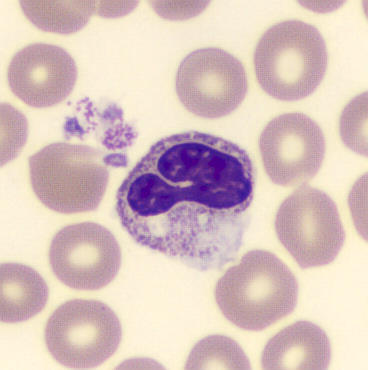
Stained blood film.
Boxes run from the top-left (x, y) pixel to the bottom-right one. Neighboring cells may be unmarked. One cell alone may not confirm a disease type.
Neutrophil: (115, 125) to (257, 274)